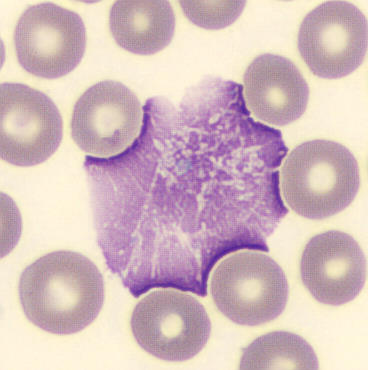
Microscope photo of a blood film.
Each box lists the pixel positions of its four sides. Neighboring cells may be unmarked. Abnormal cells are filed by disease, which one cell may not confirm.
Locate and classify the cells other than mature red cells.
Lysed cell: left=85, top=80, right=292, bottom=304